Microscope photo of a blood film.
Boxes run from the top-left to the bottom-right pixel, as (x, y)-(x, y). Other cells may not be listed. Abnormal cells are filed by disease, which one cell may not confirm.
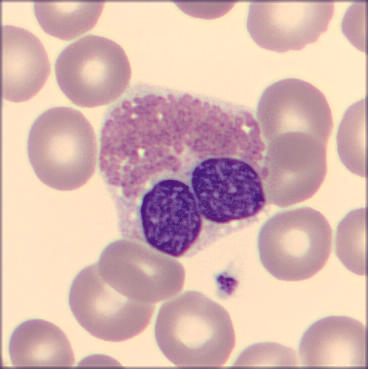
Eosinophil: (94, 81)-(266, 258)